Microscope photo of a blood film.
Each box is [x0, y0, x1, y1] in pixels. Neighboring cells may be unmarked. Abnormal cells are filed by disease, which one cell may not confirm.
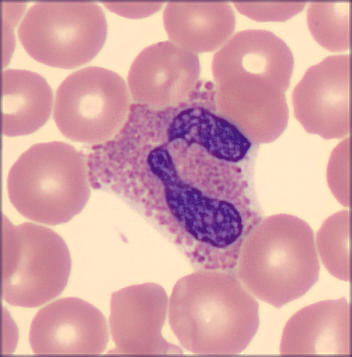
Eosinophil: [87, 82, 260, 273]